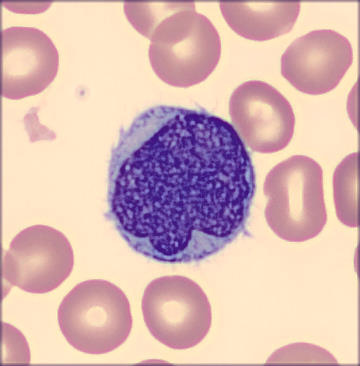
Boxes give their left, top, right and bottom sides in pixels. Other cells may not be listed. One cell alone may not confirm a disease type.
Microscope photo of a blood film.
Marginal zone lymphoma cell: left=103, top=103, right=257, bottom=265